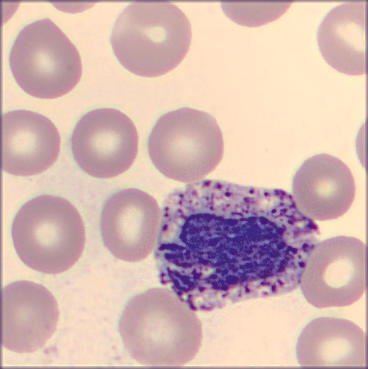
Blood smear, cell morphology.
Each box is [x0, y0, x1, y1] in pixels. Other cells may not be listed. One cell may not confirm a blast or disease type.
Basophil: [151, 176, 317, 313]